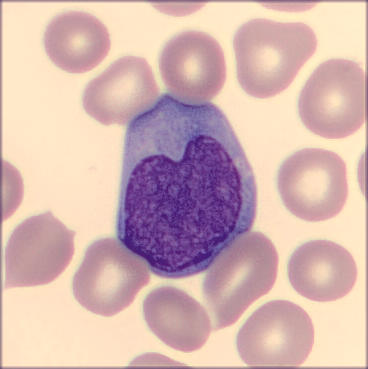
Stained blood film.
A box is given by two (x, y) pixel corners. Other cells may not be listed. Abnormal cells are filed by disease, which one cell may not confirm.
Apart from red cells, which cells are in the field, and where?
Hyperbasophilic/activated lymphocyte: (113, 95)-(257, 278)